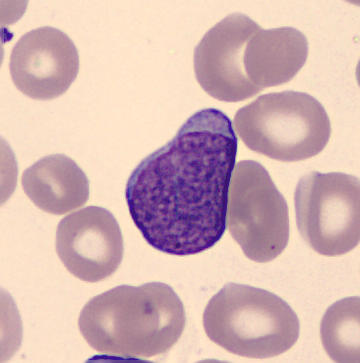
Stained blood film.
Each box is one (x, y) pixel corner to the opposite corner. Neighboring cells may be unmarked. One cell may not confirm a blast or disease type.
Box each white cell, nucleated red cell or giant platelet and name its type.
Lymphoblast: (122, 107) to (236, 257)